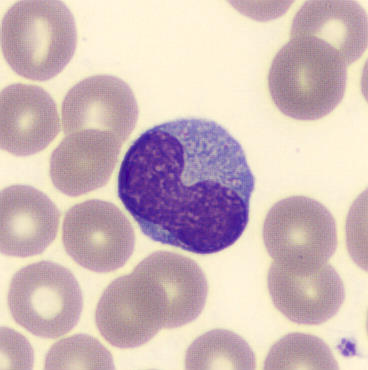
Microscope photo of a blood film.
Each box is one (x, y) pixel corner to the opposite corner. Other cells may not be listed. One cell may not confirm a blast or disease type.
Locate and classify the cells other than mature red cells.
Hyperbasophilic/activated lymphocyte: (116, 114) to (258, 259)